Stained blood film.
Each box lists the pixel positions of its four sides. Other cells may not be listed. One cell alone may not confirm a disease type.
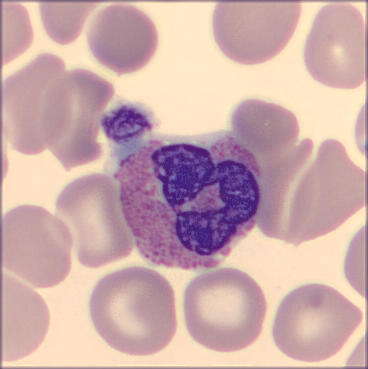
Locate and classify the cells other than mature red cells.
Eosinophil: left=114, top=128, right=261, bottom=271